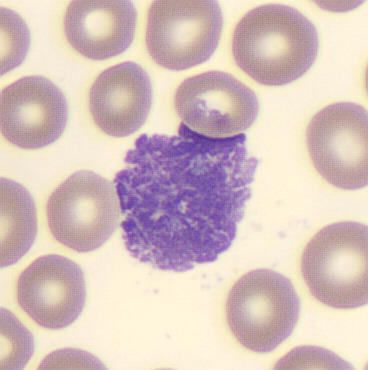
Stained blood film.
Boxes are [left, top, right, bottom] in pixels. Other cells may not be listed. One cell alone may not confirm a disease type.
Lysed cell: [104, 113, 261, 274]